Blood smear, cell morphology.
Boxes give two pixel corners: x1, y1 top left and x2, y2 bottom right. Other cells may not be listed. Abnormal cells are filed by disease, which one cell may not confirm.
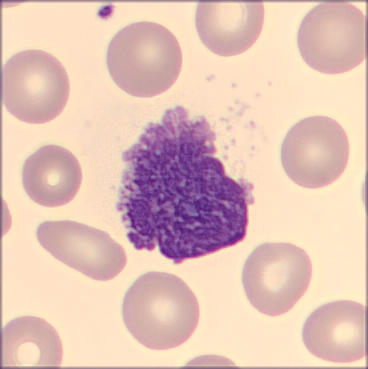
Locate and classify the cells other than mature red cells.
Lysed cell: x1=115 y1=108 x2=254 y2=265